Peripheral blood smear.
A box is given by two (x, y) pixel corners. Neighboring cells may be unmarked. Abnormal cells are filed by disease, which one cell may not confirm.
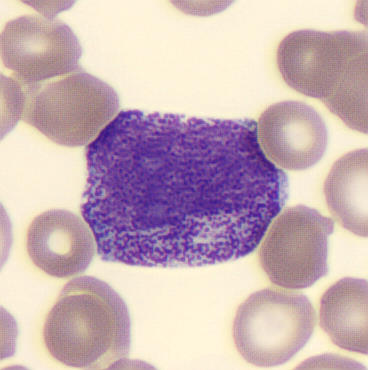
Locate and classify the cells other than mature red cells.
Promyelocyte: (76, 104)-(289, 272)